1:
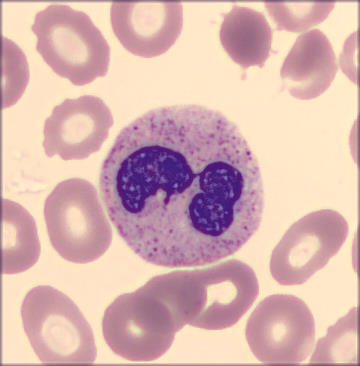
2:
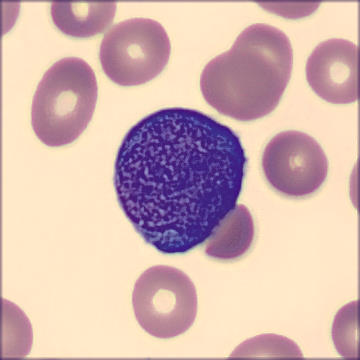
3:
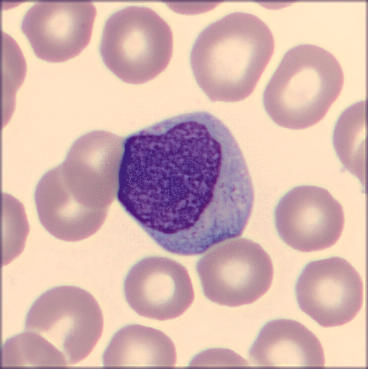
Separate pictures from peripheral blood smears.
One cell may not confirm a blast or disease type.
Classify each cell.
1: neutrophil
2: acute promyelocytic leukemia (AML-M3) cell
3: hyperbasophilic/activated lymphocyte